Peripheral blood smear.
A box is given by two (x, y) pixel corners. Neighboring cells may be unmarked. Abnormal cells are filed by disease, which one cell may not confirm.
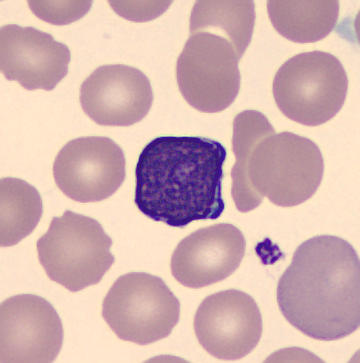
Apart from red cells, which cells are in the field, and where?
Sézary cell: (132, 132)-(226, 227)